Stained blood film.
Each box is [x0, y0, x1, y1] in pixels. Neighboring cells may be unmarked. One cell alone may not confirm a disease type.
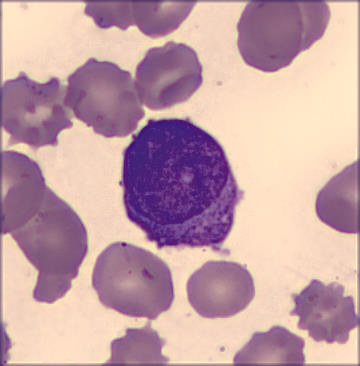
Acute promyelocytic leukemia (AML-M3) cell: [118, 117, 242, 250]